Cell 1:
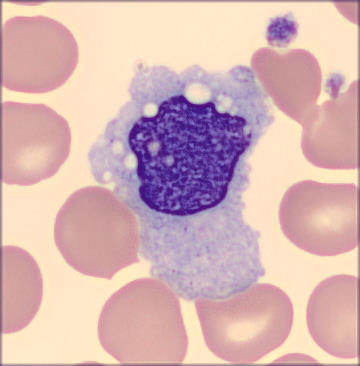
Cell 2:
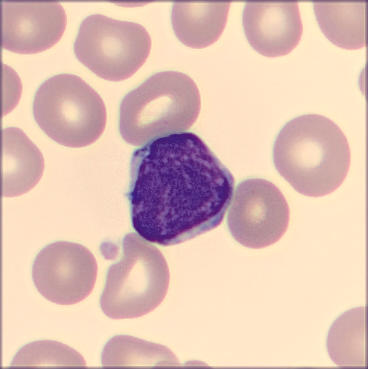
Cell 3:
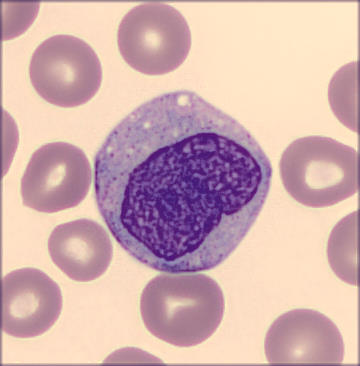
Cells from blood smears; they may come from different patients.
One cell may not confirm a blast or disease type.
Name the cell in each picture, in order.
Cell 1: monocyte
Cell 2: chronic lymphocytic leukemia cell
Cell 3: monocyte